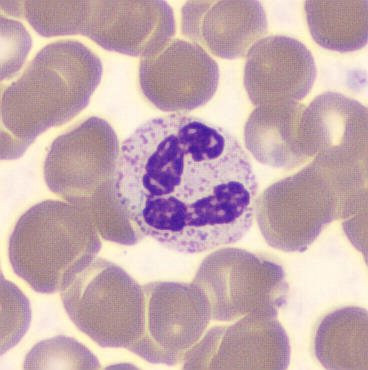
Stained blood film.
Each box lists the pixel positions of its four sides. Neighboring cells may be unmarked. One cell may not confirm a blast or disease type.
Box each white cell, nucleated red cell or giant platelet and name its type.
Neutrophil: left=117, top=109, right=259, bottom=257